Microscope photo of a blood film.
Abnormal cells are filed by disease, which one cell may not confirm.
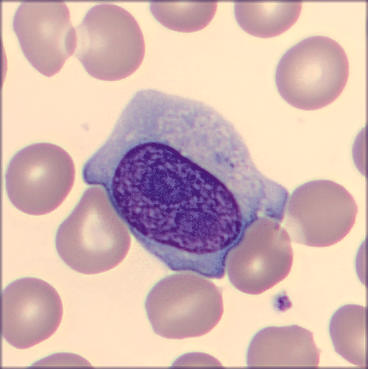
Hyperbasophilic/activated lymphocyte.